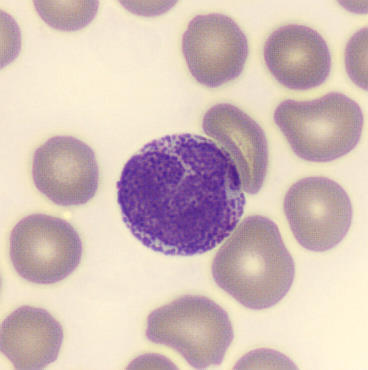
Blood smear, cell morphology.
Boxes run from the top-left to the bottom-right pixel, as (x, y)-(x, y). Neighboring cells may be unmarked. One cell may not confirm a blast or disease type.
Basophil: (114, 129)-(245, 258)